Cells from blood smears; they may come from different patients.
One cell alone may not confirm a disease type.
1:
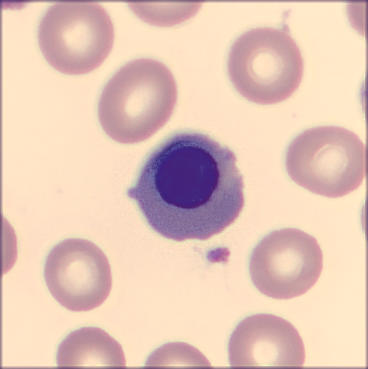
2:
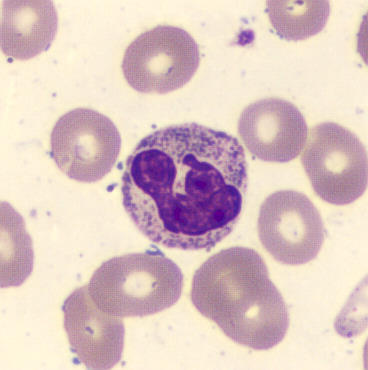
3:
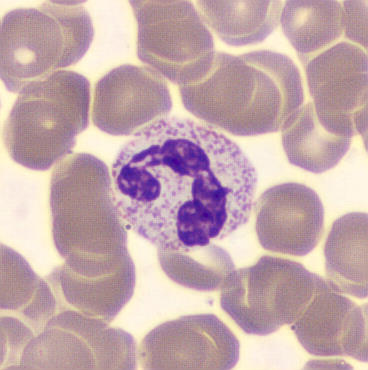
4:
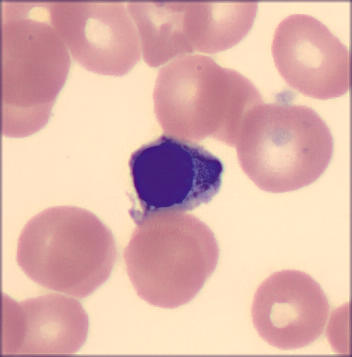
1: erythroblast
2: neutrophil
3: neutrophil
4: erythroblast